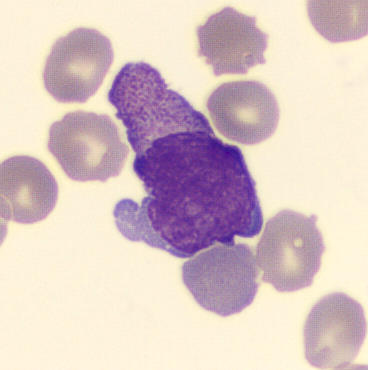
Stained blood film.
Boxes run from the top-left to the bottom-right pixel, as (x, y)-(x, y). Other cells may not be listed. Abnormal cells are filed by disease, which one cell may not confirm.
Acute promyelocytic leukemia (AML-M3) cell: (107, 61)-(260, 258)